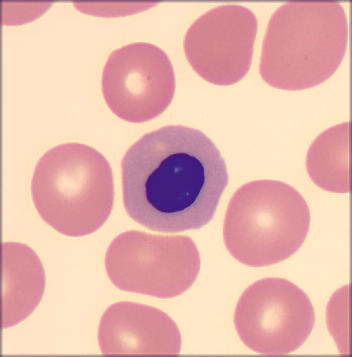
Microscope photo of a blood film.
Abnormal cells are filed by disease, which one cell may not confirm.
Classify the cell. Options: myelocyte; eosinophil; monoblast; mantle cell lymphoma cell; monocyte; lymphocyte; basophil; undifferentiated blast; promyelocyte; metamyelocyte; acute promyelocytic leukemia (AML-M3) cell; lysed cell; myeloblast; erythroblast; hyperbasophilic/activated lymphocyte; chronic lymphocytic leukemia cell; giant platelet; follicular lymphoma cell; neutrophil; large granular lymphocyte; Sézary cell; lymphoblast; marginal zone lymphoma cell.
Erythroblast.